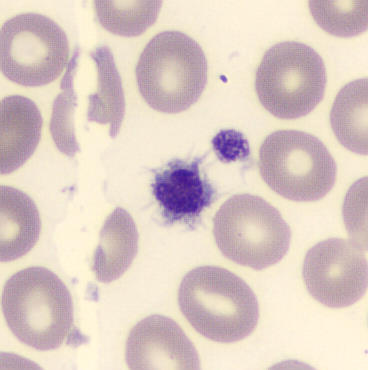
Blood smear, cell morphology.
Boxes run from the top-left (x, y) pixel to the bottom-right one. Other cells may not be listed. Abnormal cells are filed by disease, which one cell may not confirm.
(149, 156) to (216, 230): giant platelet